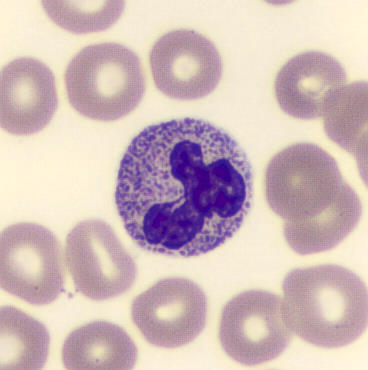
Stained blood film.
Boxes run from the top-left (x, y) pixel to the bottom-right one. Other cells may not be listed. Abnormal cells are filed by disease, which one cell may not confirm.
Neutrophil: (111, 115) to (257, 261)